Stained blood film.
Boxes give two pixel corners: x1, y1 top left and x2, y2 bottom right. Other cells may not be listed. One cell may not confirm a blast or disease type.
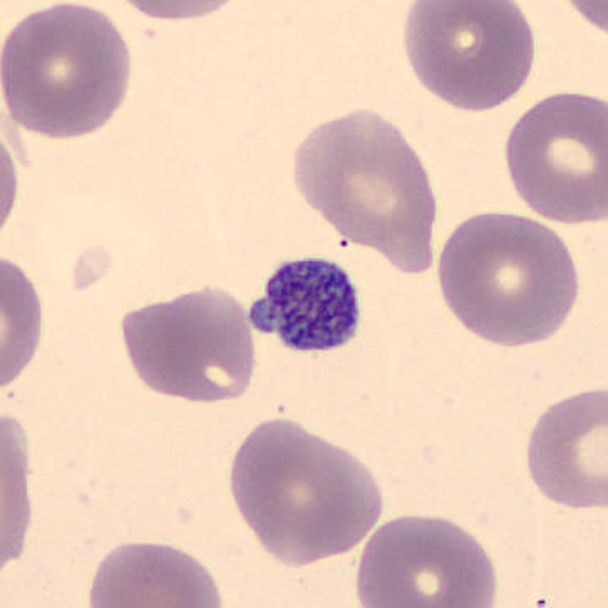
Giant platelet: x1=240 y1=249 x2=364 y2=369